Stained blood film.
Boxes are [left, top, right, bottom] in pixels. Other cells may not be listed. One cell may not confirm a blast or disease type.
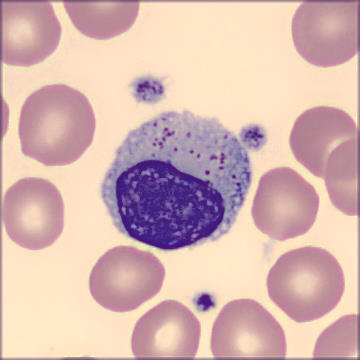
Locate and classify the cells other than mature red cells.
Large granular lymphocyte: [99, 109, 252, 254]